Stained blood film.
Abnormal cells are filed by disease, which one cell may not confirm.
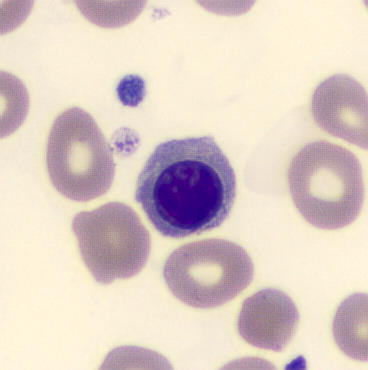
This is an erythroblast.